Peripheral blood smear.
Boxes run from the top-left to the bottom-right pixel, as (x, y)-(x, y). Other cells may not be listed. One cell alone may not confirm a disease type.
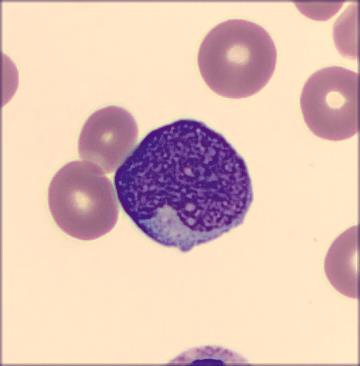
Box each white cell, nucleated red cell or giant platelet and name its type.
Lymphoblast: (113, 116)-(255, 254)